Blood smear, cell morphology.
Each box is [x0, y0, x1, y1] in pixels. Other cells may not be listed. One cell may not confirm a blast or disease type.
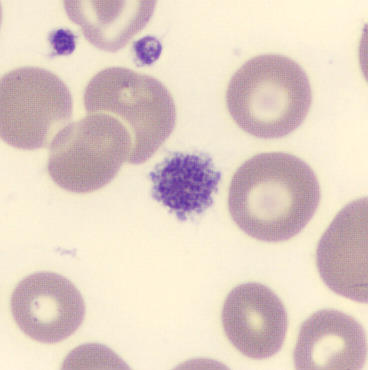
Giant platelet: [136, 140, 226, 219]